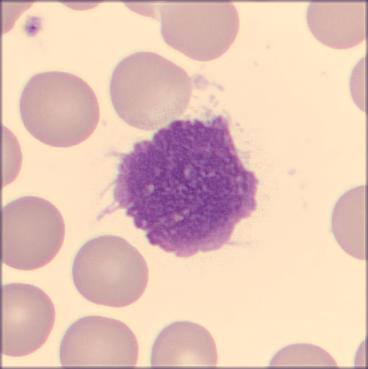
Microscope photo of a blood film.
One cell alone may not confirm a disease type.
This is a lysed cell.